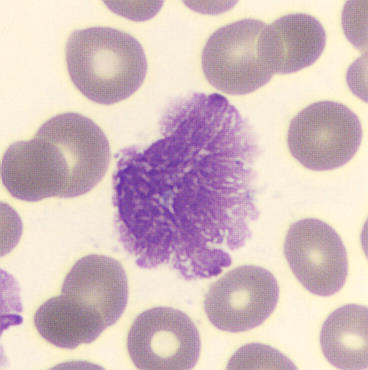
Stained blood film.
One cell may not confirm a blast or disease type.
This is a lysed cell.